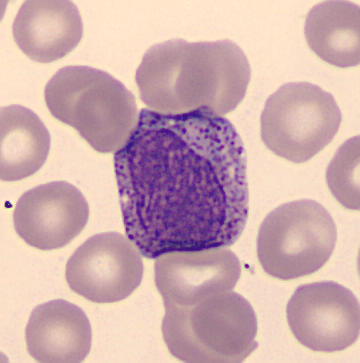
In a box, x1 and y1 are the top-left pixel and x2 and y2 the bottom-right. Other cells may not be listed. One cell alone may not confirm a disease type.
Microscope photo of a blood film.
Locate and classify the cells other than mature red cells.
Promyelocyte: x1=111 y1=101 x2=250 y2=259